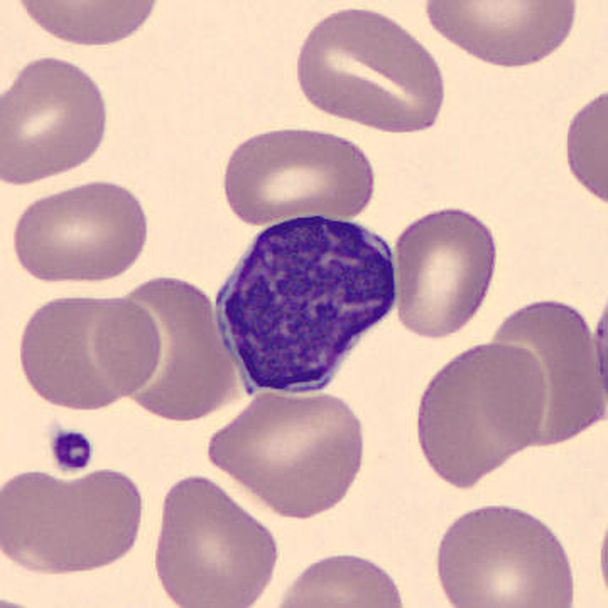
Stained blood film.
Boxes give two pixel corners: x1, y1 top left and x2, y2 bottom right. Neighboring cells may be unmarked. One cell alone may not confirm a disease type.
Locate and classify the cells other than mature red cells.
Chronic lymphocytic leukemia cell: x1=215 y1=215 x2=395 y2=395